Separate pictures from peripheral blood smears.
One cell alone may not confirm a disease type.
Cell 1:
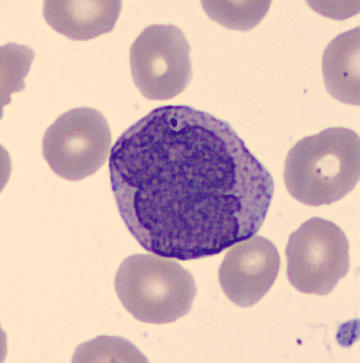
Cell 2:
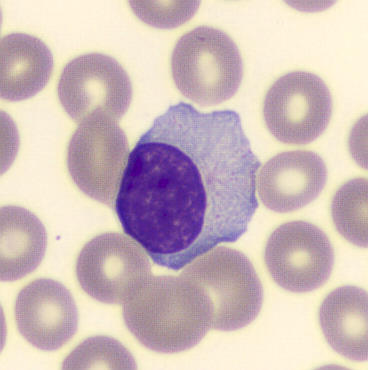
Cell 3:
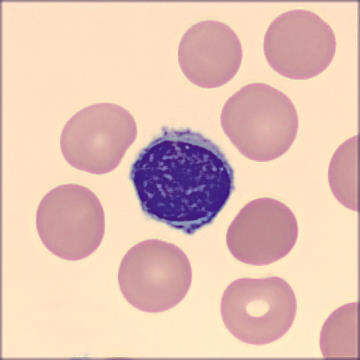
Cell 1: acute promyelocytic leukemia (AML-M3) cell
Cell 2: hyperbasophilic/activated lymphocyte
Cell 3: chronic lymphocytic leukemia cell